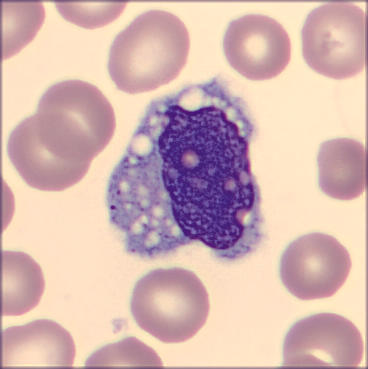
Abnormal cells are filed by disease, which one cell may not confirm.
Blood smear, cell morphology.
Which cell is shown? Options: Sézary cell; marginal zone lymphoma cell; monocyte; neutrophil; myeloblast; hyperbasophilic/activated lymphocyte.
This is a monocyte.